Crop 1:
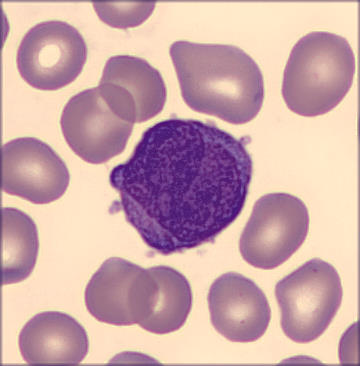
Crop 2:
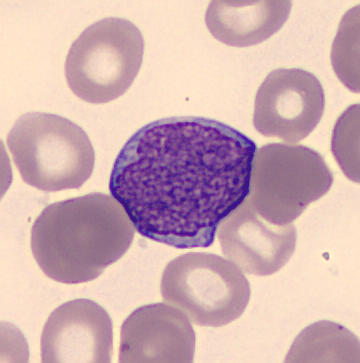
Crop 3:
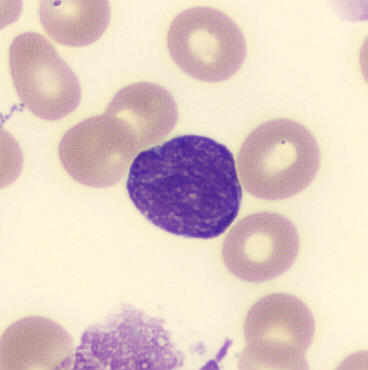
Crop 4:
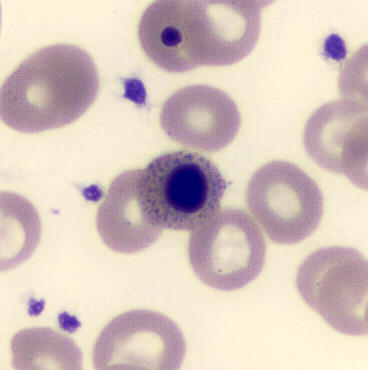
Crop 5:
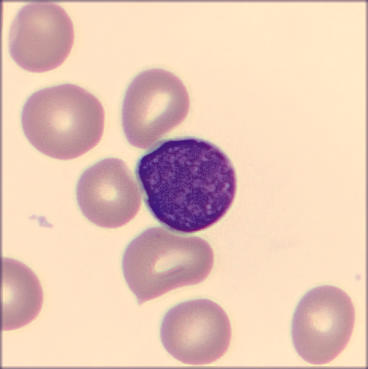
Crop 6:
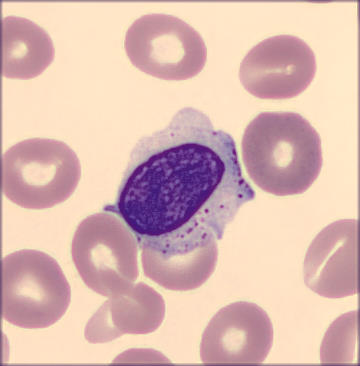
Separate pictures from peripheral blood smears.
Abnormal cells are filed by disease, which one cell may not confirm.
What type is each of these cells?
Crop 1: acute promyelocytic leukemia (AML-M3) cell
Crop 2: mantle cell lymphoma cell
Crop 3: mantle cell lymphoma cell
Crop 4: erythroblast
Crop 5: lymphoblast
Crop 6: large granular lymphocyte